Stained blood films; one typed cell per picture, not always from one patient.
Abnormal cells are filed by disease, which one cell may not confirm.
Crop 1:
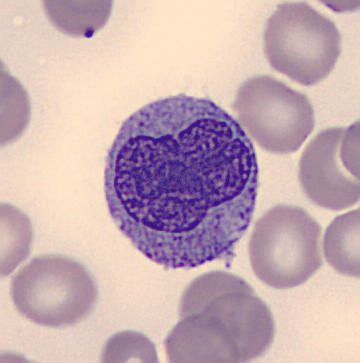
Monoblast.
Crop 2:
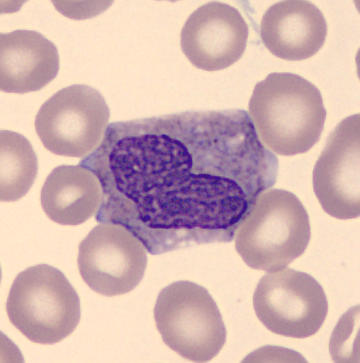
Metamyelocyte.
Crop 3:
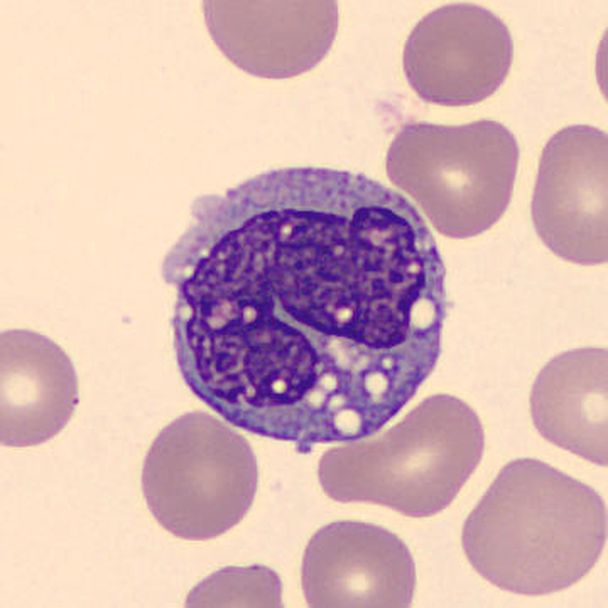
Monocyte.